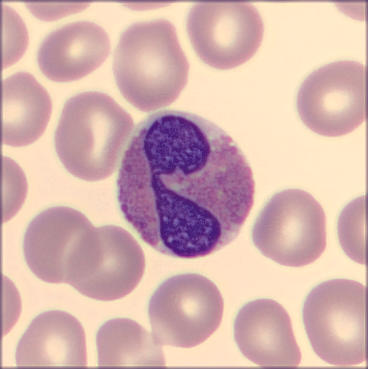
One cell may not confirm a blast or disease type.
Blood smear, cell morphology.
Eosinophil.